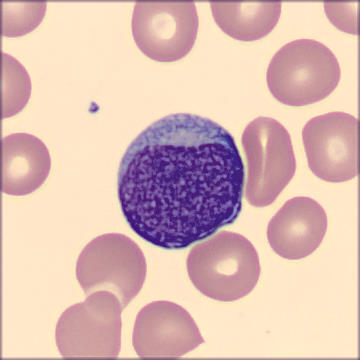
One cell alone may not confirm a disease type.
Microscope photo of a blood film.
Classified as an undifferentiated blast.